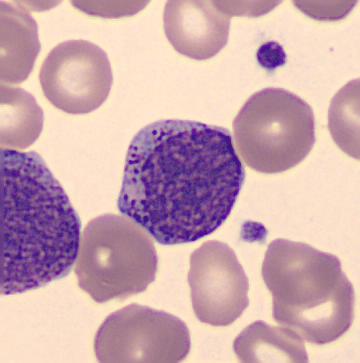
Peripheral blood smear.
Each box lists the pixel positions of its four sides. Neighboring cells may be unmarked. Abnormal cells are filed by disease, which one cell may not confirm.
Myelocyte: left=116, top=118, right=246, bottom=245